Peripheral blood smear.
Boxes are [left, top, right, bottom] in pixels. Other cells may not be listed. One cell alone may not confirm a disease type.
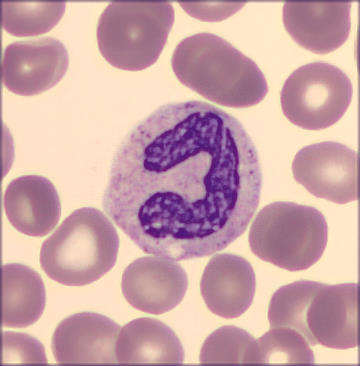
[103, 98, 262, 261]: neutrophil